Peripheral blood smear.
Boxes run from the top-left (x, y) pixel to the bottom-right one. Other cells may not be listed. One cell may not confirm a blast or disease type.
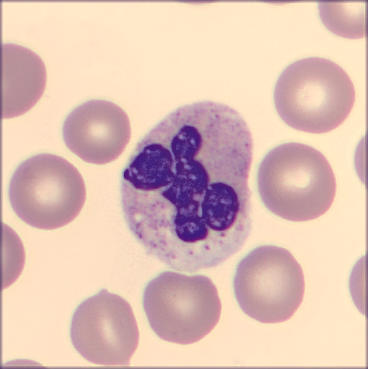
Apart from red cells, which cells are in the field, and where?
Neutrophil: (118, 101) to (257, 273)